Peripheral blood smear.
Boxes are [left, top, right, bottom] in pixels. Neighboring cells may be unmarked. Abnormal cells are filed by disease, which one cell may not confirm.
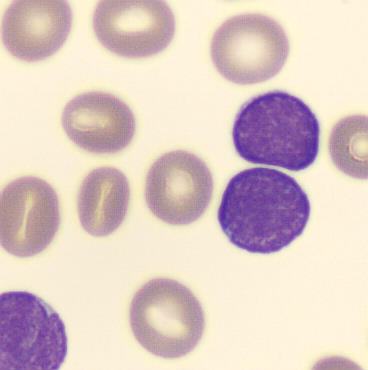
[215, 165, 314, 255]: follicular lymphoma cell
[228, 87, 322, 172]: follicular lymphoma cell